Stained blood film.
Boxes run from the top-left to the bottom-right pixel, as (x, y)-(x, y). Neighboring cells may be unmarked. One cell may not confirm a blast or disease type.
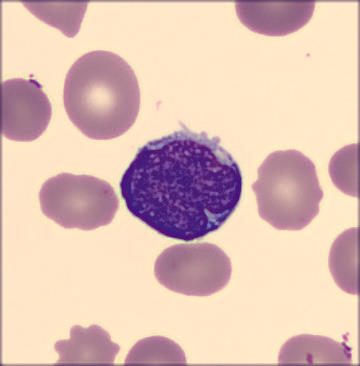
Follicular lymphoma cell: (119, 128)-(243, 241)